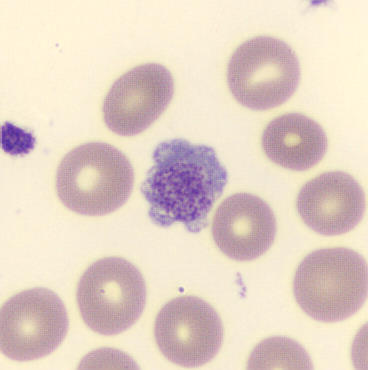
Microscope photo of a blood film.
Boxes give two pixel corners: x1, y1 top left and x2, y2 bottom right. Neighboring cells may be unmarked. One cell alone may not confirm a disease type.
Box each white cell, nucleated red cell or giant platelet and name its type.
Giant platelet: x1=141 y1=135 x2=228 y2=232